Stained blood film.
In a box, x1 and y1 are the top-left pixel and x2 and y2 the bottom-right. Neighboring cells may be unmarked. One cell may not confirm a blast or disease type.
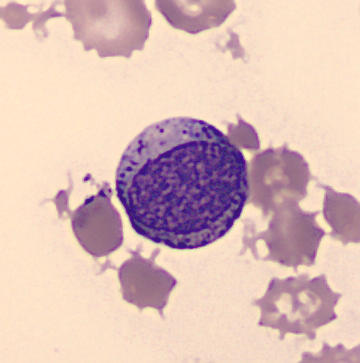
x1=113 y1=115 x2=255 y2=252: myelocyte